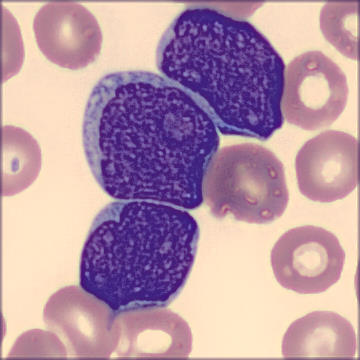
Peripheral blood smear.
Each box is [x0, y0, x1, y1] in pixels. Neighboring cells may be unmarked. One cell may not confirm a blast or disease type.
Undifferentiated blast: [79, 198, 201, 314]
Undifferentiated blast: [81, 67, 219, 209]
Undifferentiated blast: [157, 5, 286, 142]
3 cells are marked: undifferentiated blast (3).